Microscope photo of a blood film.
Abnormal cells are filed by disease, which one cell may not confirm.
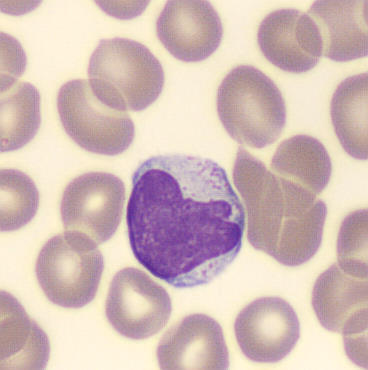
Cell type: large granular lymphocyte.